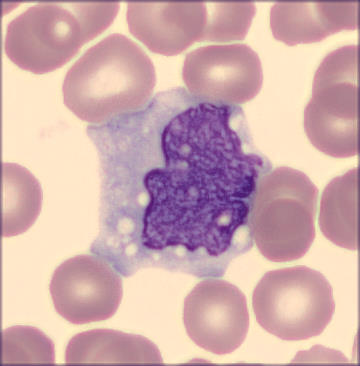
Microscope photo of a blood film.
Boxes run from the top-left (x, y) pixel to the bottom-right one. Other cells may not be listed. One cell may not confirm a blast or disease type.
Monocyte: (88, 84) to (266, 284)